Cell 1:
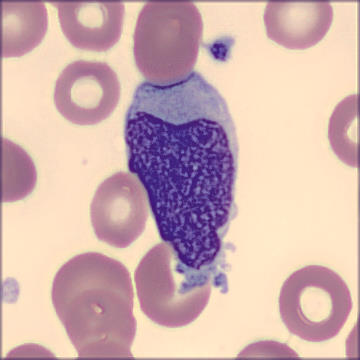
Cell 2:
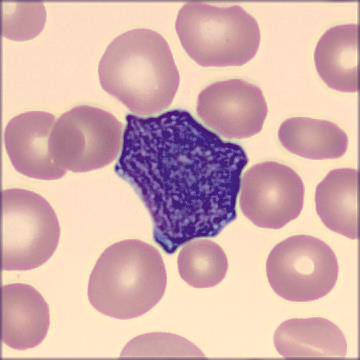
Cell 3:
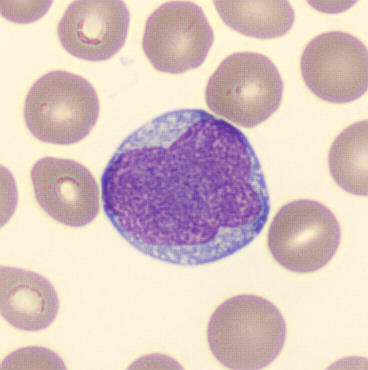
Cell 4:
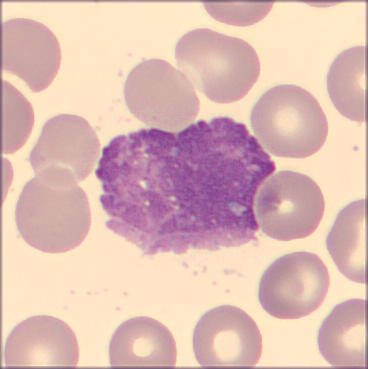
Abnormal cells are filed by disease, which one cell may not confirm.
Stained blood films; one typed cell per picture, not always from one patient.
Cell 1: myeloblast
Cell 2: lymphoblast
Cell 3: monoblast
Cell 4: lysed cell